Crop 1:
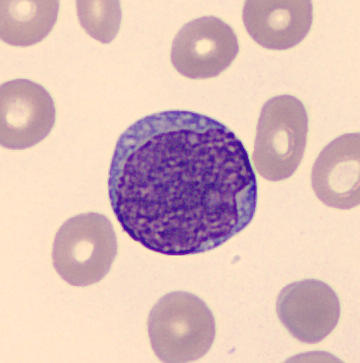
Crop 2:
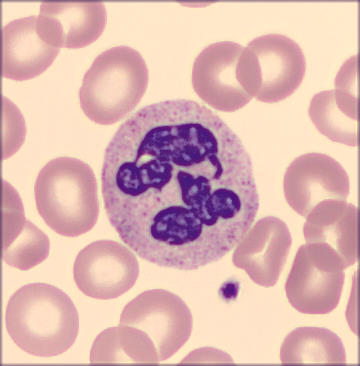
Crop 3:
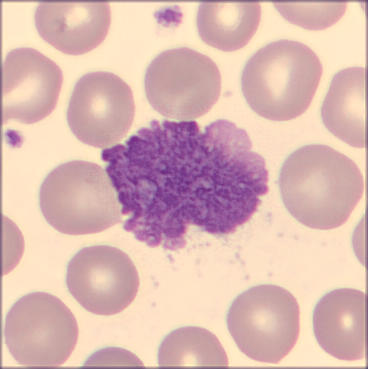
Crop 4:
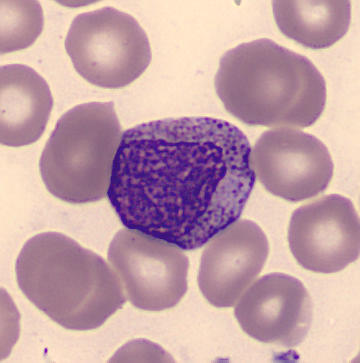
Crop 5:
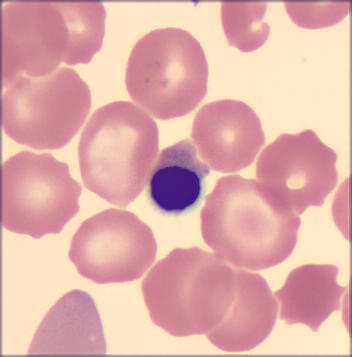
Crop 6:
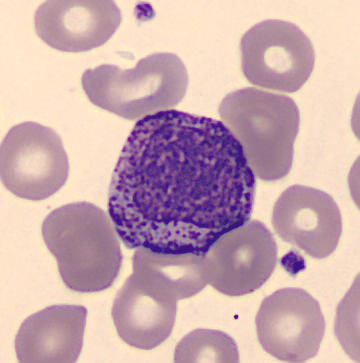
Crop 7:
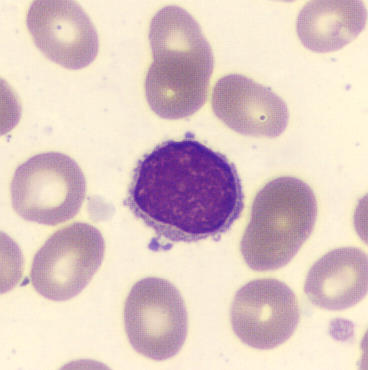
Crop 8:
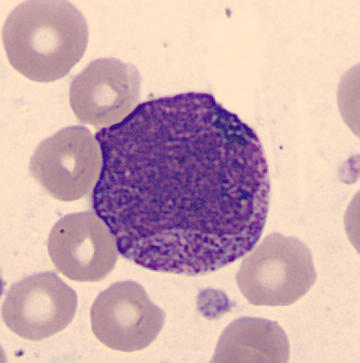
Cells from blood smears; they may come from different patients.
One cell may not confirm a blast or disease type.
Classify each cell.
Crop 1: myeloblast
Crop 2: neutrophil
Crop 3: lysed cell
Crop 4: myelocyte
Crop 5: erythroblast
Crop 6: myelocyte
Crop 7: lymphocyte
Crop 8: promyelocyte